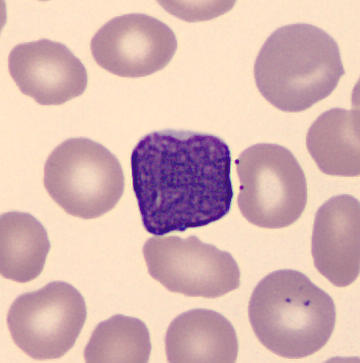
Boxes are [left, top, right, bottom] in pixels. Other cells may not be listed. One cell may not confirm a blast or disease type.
Peripheral blood smear.
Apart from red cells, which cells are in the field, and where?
Follicular lymphoma cell: [129, 126, 232, 236]